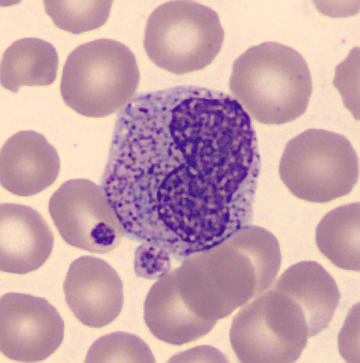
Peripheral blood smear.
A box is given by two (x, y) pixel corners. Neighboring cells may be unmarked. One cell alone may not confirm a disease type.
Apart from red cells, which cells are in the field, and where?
Metamyelocyte: (100, 83)-(261, 256)